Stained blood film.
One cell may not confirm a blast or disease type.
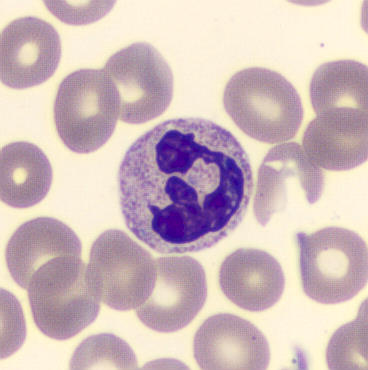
This is a neutrophil.